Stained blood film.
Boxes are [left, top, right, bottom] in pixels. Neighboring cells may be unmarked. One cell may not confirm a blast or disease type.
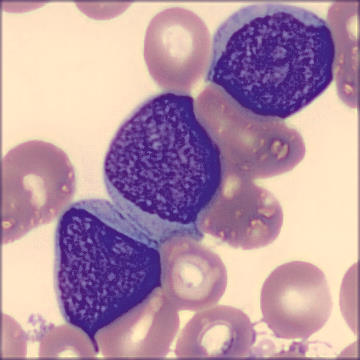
[51, 195, 164, 333]: undifferentiated blast
[103, 89, 222, 223]: undifferentiated blast
[205, 2, 340, 121]: undifferentiated blast
3 cells are marked: undifferentiated blast (3).